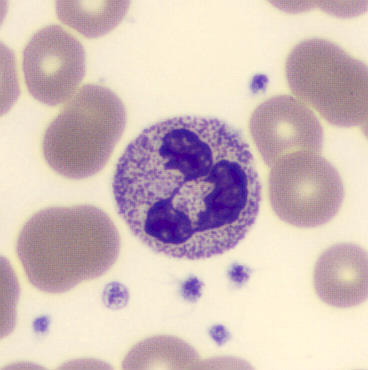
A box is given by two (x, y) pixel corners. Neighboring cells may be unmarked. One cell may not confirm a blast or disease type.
Stained blood film.
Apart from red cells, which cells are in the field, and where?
Neutrophil: (110, 112)-(264, 263)